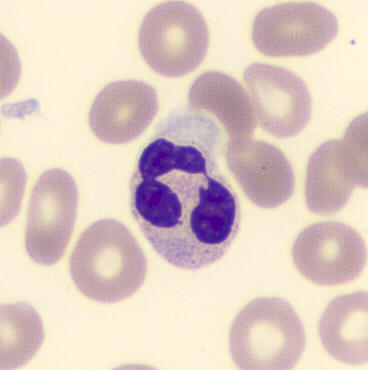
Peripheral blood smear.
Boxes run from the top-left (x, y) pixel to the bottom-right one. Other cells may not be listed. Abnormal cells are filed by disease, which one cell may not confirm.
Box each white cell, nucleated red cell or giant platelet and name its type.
Neutrophil: (128, 111) to (241, 270)